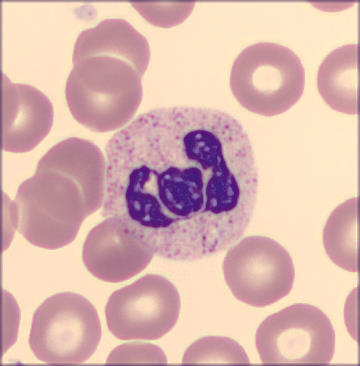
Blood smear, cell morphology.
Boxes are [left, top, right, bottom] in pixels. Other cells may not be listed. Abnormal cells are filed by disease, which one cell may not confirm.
Neutrophil: [103, 102, 259, 261]